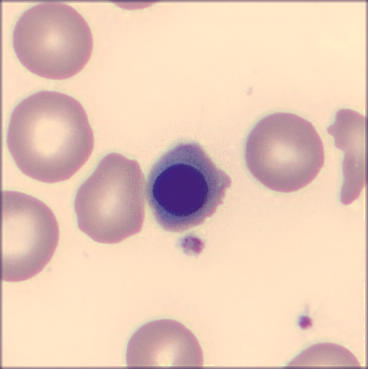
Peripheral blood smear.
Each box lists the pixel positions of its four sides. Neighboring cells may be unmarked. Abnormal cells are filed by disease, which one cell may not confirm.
Erythroblast: left=143, top=141, right=228, bottom=231